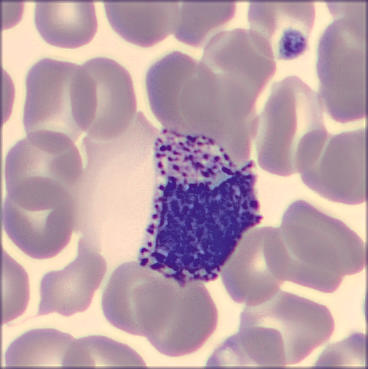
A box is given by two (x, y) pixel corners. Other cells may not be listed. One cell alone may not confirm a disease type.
Peripheral blood smear.
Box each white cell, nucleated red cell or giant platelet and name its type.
Basophil: (139, 126)-(261, 286)